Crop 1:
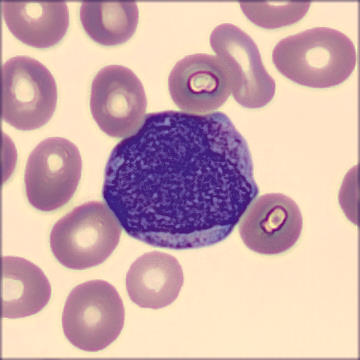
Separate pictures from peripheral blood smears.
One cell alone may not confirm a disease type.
Acute promyelocytic leukemia (AML-M3) cell.
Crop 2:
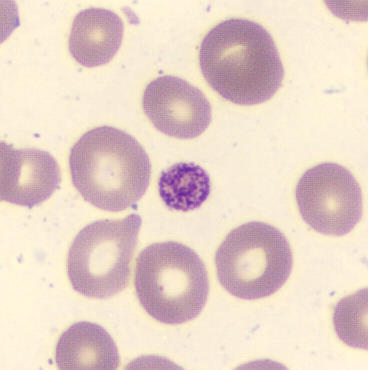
Giant platelet.
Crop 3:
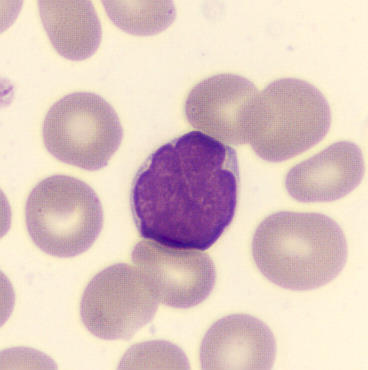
Mantle cell lymphoma cell.
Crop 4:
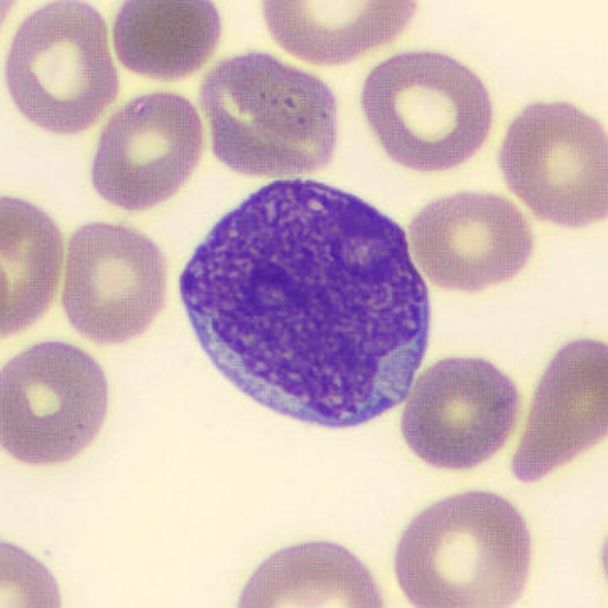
Myeloblast.